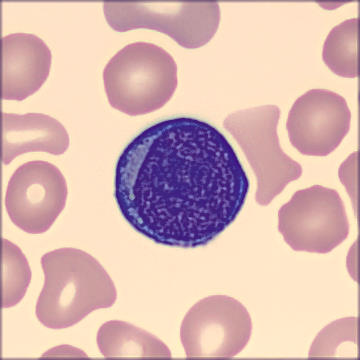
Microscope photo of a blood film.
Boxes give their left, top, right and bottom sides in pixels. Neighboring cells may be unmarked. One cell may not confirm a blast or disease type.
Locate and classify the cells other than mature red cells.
Lymphoblast: left=112, top=114, right=250, bottom=251